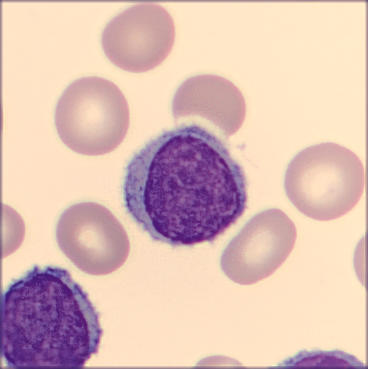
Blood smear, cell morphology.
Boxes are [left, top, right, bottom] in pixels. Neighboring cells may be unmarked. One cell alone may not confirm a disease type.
Marginal zone lymphoma cell: [0, 256, 103, 369]
Marginal zone lymphoma cell: [121, 124, 248, 248]